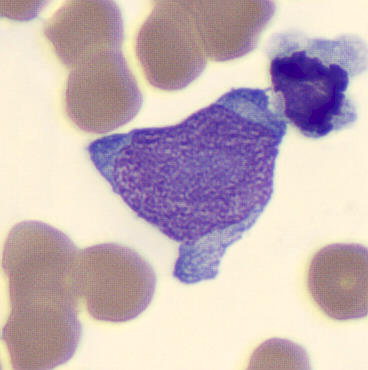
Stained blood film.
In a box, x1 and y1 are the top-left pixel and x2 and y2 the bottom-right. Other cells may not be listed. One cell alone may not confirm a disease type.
Undifferentiated blast: x1=86 y1=88 x2=287 y2=287